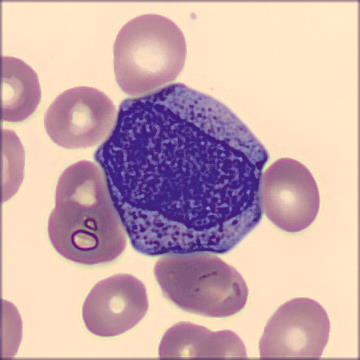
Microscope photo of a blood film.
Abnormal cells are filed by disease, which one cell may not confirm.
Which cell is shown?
This is an acute promyelocytic leukemia (AML-M3) cell.